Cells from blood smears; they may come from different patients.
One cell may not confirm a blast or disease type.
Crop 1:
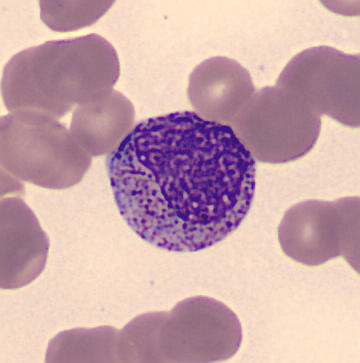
Myelocyte.
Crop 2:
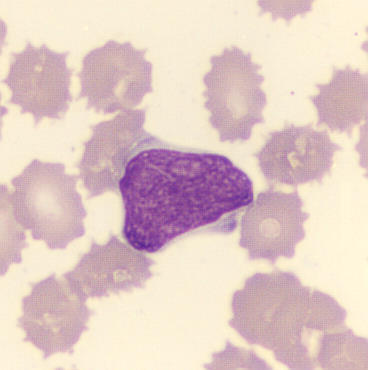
Undifferentiated blast.
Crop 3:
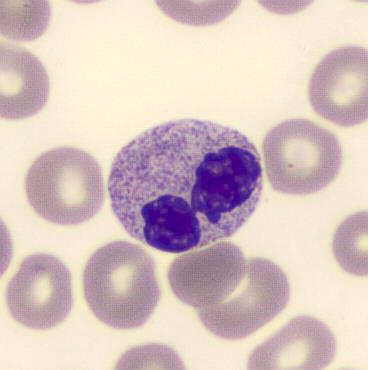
Neutrophil.
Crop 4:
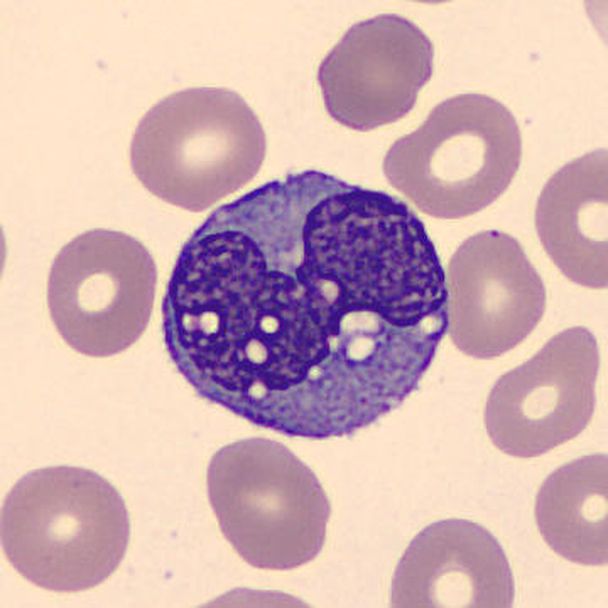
Monocyte.